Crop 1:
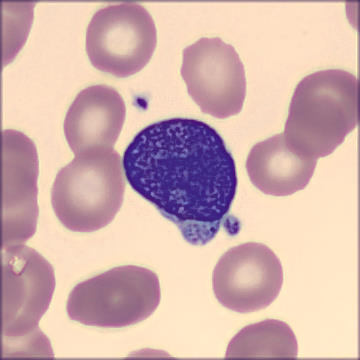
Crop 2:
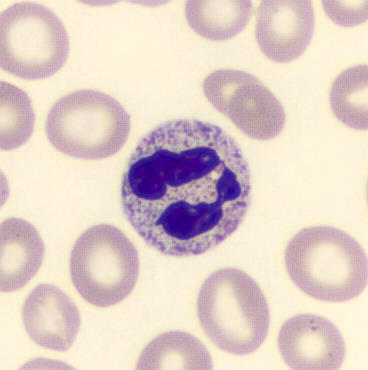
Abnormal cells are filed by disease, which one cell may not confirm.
Separate pictures from peripheral blood smears.
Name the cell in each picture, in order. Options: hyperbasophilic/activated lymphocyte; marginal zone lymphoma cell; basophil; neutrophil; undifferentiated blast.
Crop 1: undifferentiated blast
Crop 2: neutrophil